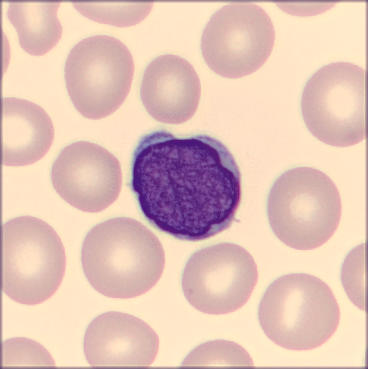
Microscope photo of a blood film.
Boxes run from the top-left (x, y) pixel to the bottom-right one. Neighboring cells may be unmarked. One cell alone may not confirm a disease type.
Sézary cell: (129, 128) to (242, 241)